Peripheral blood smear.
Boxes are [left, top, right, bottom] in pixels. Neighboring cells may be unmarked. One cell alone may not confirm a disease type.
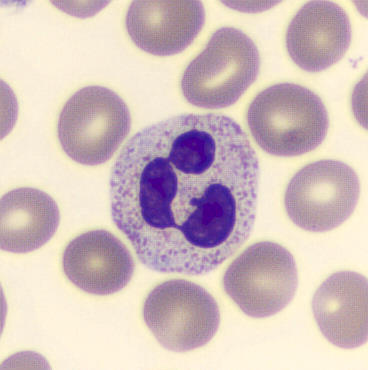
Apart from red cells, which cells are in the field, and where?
Neutrophil: [106, 109, 261, 277]